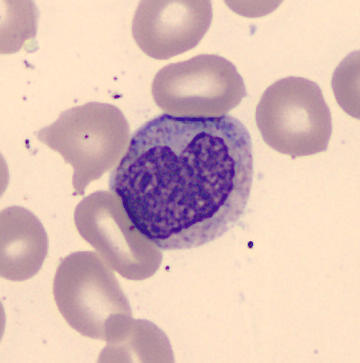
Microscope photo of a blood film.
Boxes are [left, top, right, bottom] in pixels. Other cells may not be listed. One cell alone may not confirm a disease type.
Metamyelocyte: [110, 112, 255, 252]